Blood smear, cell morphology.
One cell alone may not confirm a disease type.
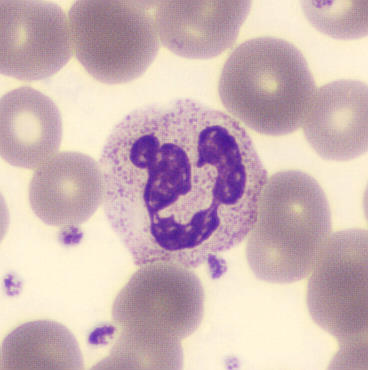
Neutrophil.